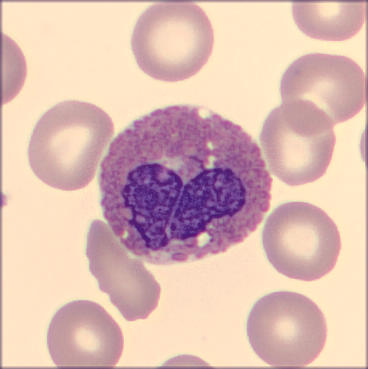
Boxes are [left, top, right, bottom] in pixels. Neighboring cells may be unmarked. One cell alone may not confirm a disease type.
Stained blood film.
[97, 101, 274, 265]: eosinophil